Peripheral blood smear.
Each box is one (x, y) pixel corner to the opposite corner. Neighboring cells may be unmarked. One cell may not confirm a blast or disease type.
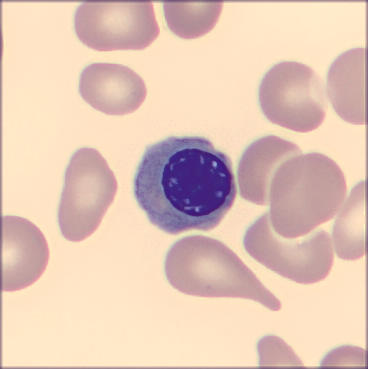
(132, 132) to (234, 236): erythroblast